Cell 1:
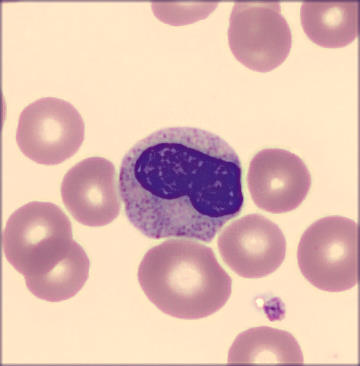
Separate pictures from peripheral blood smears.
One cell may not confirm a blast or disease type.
Metamyelocyte.
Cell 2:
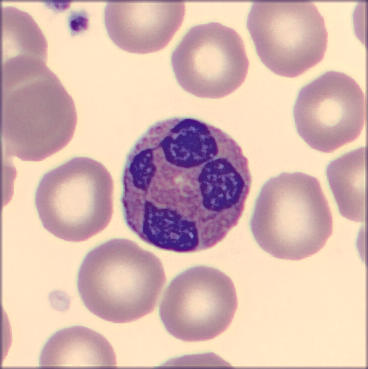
Eosinophil.
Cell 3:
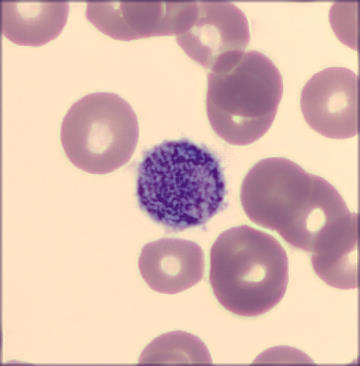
Giant platelet.